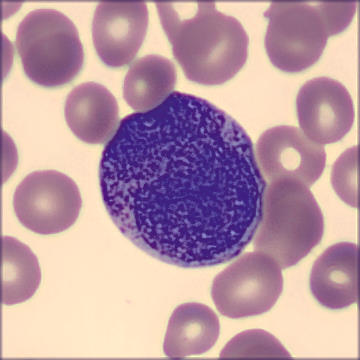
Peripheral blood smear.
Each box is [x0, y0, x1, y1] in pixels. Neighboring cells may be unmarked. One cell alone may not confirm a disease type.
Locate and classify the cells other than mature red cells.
Acute promyelocytic leukemia (AML-M3) cell: [95, 91, 266, 271]